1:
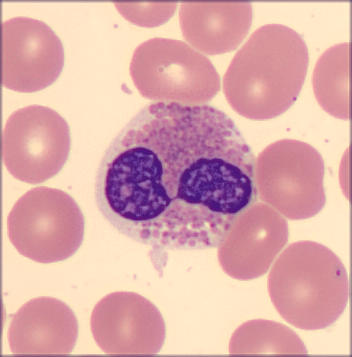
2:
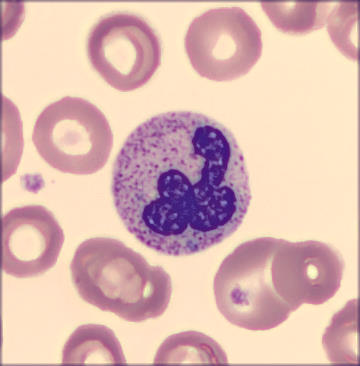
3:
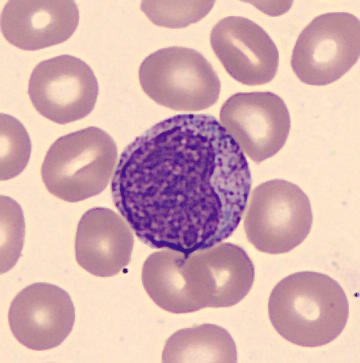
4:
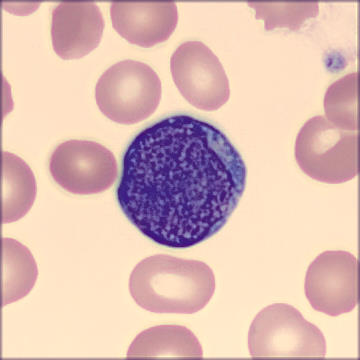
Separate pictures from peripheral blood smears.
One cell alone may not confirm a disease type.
1: eosinophil
2: neutrophil
3: myelocyte
4: lymphoblast